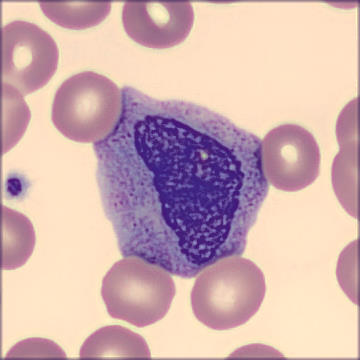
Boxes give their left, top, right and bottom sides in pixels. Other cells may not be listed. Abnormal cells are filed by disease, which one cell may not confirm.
Microscope photo of a blood film.
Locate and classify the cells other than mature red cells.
Monocyte: left=92, top=86, right=266, bottom=282